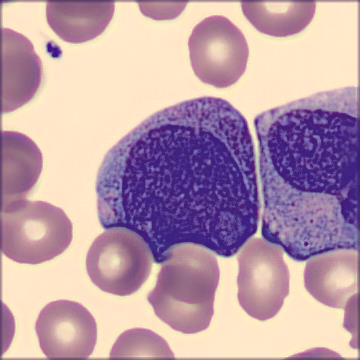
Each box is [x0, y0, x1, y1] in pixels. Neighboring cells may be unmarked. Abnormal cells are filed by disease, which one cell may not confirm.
Stained blood film.
[94, 95, 259, 264]: acute promyelocytic leukemia (AML-M3) cell
[263, 69, 348, 249]: acute promyelocytic leukemia (AML-M3) cell